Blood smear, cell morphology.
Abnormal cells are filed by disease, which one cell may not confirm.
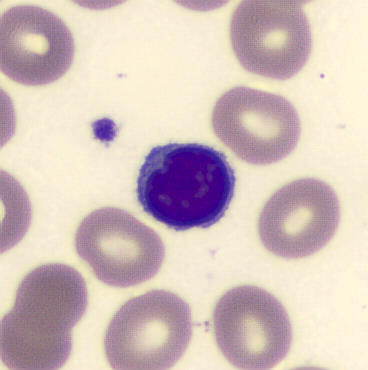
Classified as a lymphocyte.